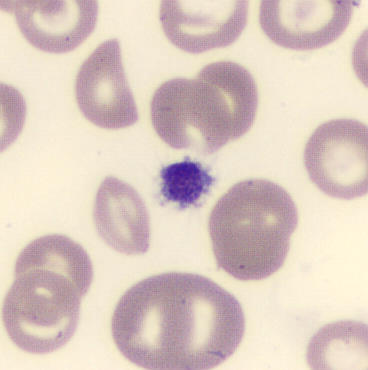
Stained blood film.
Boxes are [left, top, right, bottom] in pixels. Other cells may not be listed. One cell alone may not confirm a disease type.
Giant platelet: [140, 149, 217, 212]